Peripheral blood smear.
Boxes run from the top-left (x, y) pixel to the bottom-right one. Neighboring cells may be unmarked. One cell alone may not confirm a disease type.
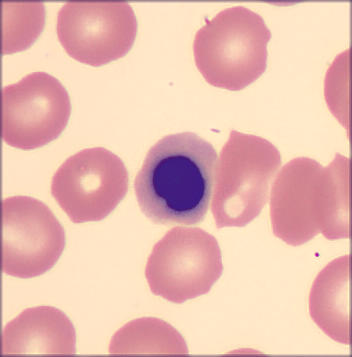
(133, 132) to (219, 225): erythroblast